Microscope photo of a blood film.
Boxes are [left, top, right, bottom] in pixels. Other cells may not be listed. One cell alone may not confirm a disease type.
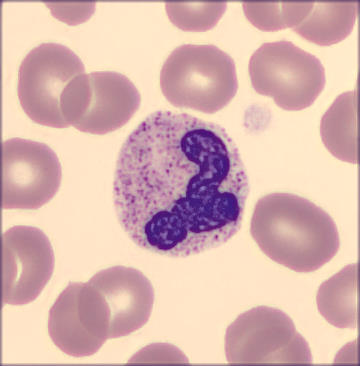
Neutrophil: [111, 107, 248, 256]